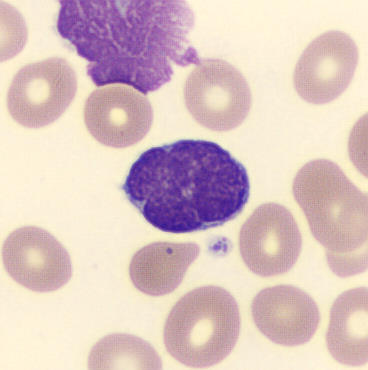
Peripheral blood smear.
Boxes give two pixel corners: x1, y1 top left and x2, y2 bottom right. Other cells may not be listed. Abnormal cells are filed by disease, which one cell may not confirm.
Lysed cell: x1=40 y1=0 x2=214 y2=111
Mantle cell lymphoma cell: x1=121 y1=135 x2=252 y2=235